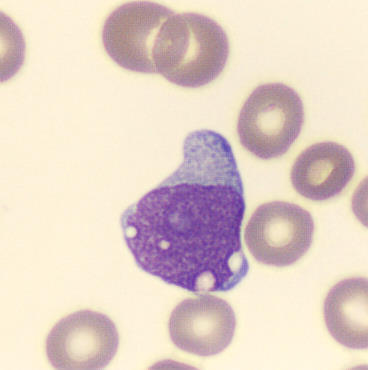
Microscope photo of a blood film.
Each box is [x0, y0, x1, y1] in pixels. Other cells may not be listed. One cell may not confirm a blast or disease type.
Undifferentiated blast: [118, 125, 254, 298]